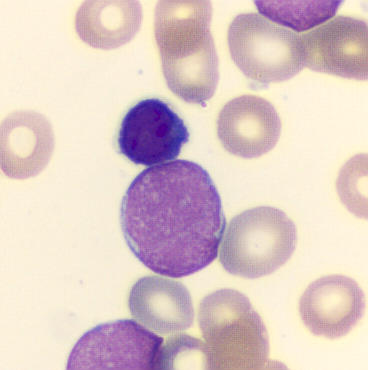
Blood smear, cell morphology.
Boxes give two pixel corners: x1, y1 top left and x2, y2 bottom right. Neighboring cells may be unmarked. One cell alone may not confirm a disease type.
Lymphoblast: x1=116 y1=157 x2=227 y2=277